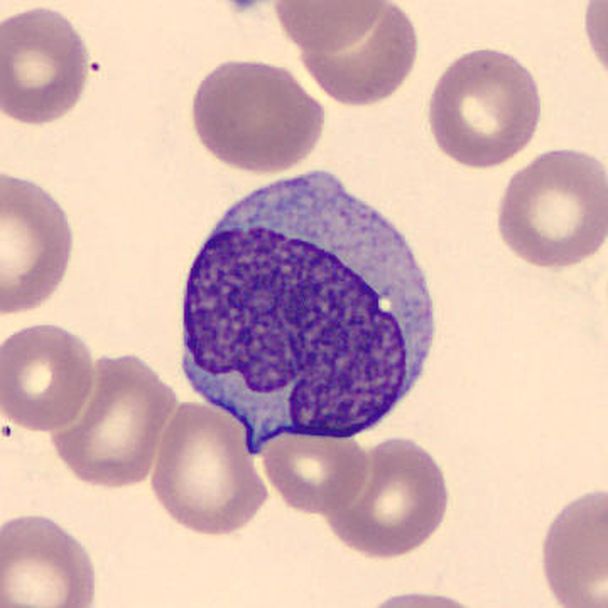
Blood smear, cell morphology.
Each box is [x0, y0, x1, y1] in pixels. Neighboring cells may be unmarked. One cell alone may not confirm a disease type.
Monoblast: [176, 170, 440, 455]